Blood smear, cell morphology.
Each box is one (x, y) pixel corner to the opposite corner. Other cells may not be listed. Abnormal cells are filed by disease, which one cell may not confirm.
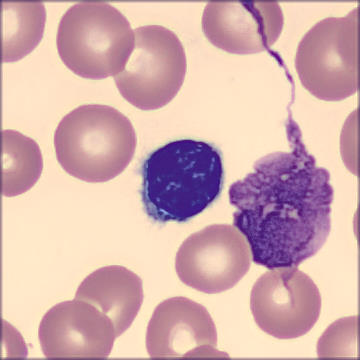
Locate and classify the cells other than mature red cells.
Chronic lymphocytic leukemia cell: (137, 135) to (226, 225)
Lysed cell: (219, 149) to (340, 253)